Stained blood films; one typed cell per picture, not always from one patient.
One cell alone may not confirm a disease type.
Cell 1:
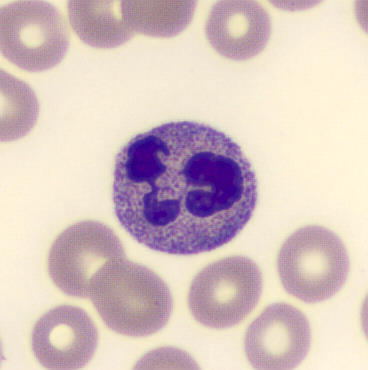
Neutrophil.
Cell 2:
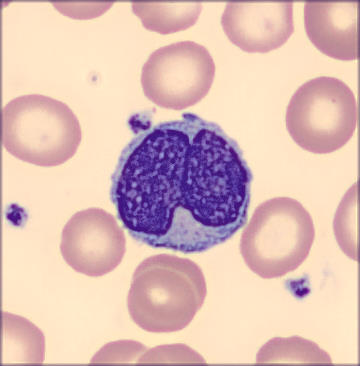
Follicular lymphoma cell.